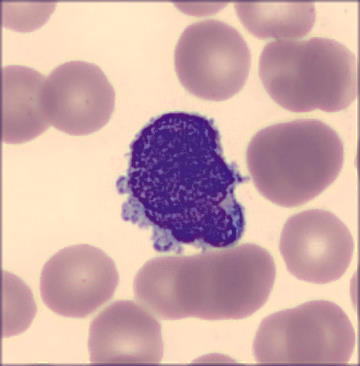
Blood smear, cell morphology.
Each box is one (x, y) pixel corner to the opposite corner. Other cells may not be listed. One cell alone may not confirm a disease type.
Acute promyelocytic leukemia (AML-M3) cell: (119, 108) to (243, 251)